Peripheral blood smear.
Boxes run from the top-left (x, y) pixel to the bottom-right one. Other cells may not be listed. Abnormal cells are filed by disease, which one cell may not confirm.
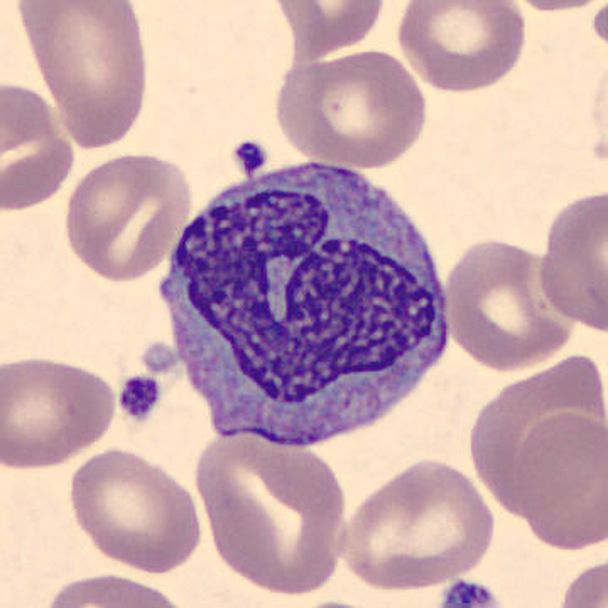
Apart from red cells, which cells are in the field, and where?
Monocyte: (157, 159) to (453, 449)